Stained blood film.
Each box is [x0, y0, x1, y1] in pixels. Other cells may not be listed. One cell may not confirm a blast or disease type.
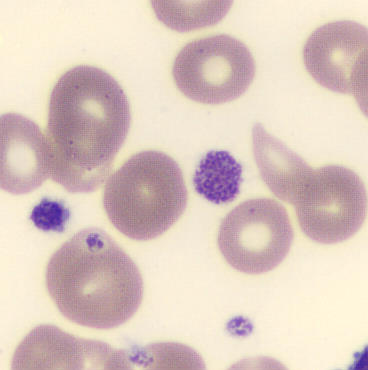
[192, 135, 255, 212]: giant platelet